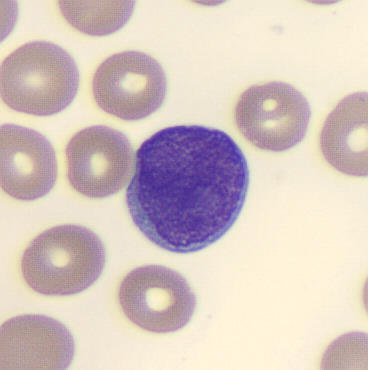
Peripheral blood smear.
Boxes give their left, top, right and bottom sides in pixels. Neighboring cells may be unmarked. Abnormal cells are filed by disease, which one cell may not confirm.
Undifferentiated blast: left=124, top=120, right=253, bottom=258